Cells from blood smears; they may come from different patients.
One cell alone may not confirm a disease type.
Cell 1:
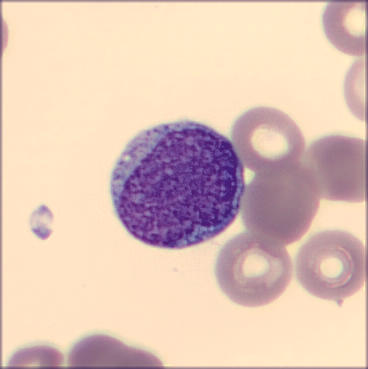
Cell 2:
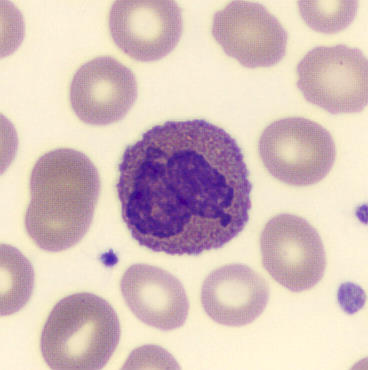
Cell 1: myeloblast
Cell 2: eosinophil